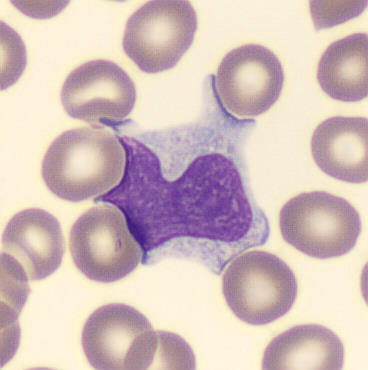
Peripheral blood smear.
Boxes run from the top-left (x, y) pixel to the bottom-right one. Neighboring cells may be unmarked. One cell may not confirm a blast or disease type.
(103, 55) to (269, 213): hyperbasophilic/activated lymphocyte